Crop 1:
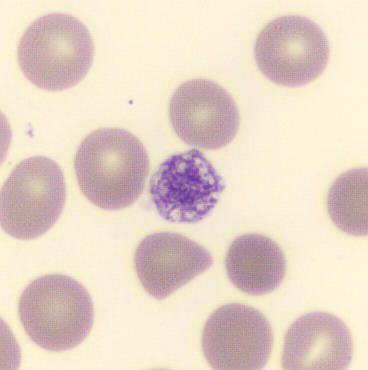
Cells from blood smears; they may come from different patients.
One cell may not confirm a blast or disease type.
Giant platelet.
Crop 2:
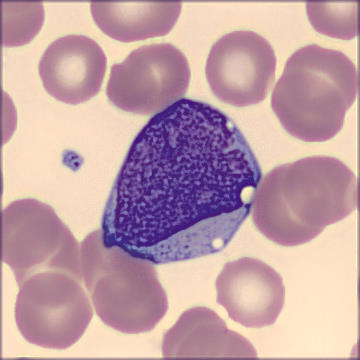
Myeloblast.